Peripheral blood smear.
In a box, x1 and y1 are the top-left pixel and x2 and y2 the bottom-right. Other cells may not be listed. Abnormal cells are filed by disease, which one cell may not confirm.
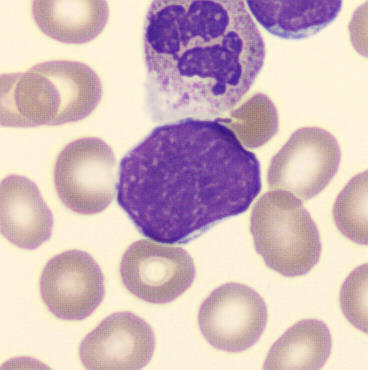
Mantle cell lymphoma cell: x1=113 y1=112 x2=263 y2=246
Neutrophil: x1=141 y1=0 x2=266 y2=128